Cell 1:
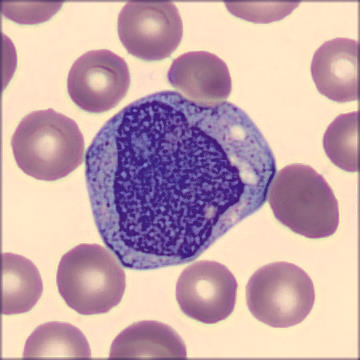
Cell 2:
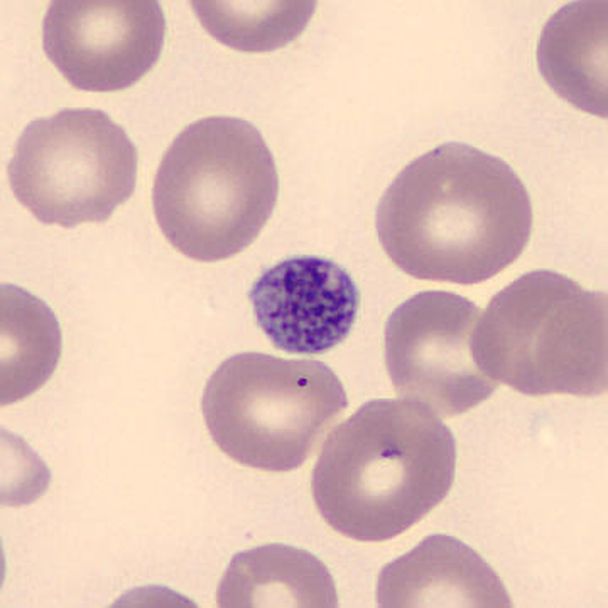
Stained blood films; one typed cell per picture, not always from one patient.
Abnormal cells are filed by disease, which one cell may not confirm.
Cell 1: acute promyelocytic leukemia (AML-M3) cell
Cell 2: giant platelet